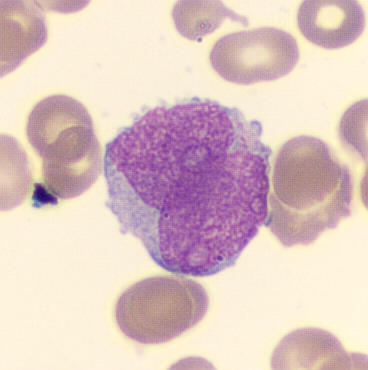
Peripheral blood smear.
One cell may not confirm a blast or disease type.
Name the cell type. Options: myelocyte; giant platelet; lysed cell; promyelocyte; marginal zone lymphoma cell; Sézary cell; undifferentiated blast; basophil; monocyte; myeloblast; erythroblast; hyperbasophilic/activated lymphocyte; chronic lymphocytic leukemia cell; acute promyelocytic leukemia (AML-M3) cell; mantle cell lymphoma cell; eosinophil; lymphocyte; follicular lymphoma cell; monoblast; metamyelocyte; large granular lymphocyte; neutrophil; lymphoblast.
This is an acute promyelocytic leukemia (AML-M3) cell.